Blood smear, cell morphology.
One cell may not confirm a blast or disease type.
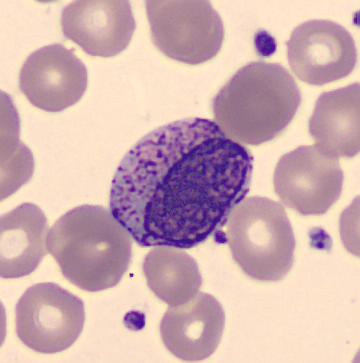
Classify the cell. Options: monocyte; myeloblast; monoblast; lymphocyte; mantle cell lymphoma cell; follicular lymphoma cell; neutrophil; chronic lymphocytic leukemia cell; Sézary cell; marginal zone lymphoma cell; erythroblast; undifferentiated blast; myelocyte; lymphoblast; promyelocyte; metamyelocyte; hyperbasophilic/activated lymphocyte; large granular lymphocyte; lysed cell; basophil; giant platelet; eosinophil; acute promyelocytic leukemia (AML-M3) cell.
Myelocyte.